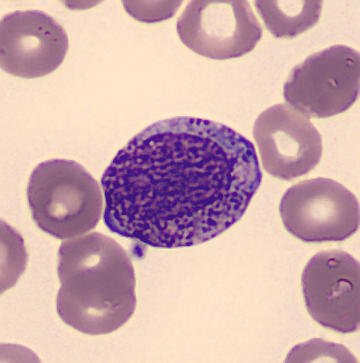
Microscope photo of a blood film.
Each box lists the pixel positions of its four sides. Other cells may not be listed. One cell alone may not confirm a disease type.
left=99, top=113, right=263, bottom=251: myelocyte or promyelocyte (labeled differently on repeated readings)